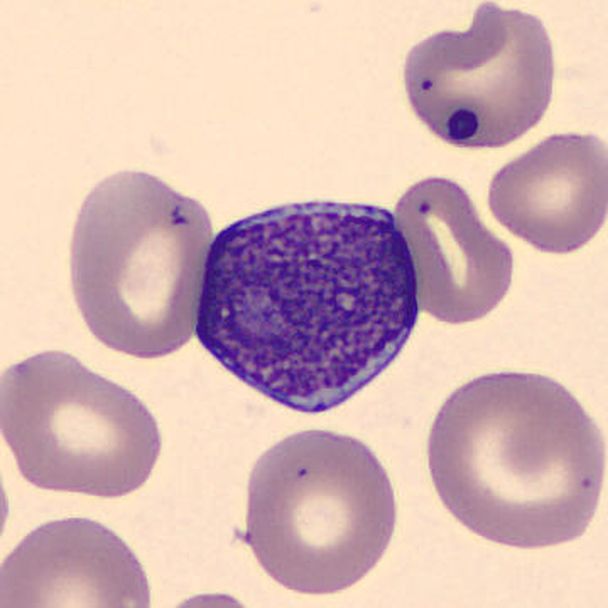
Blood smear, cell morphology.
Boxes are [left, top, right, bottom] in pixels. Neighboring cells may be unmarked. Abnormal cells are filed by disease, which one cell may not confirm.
[182, 194, 413, 414]: undifferentiated blast